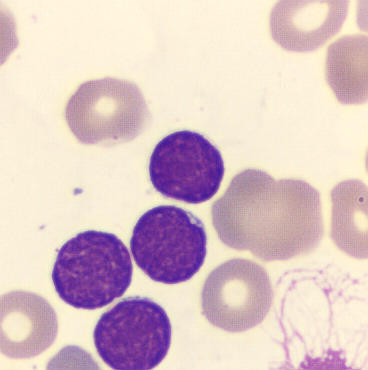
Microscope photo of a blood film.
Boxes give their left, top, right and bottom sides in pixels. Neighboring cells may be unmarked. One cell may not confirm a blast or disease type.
left=50, top=228, right=132, bottom=309: follicular lymphoma cell
left=91, top=296, right=175, bottom=369: follicular lymphoma cell
left=129, top=203, right=209, bottom=284: follicular lymphoma cell
left=146, top=127, right=227, bottom=204: follicular lymphoma cell
4 cells are marked: follicular lymphoma cell (4).